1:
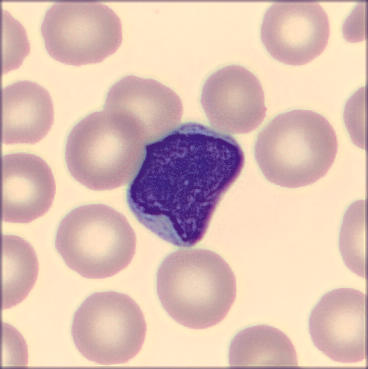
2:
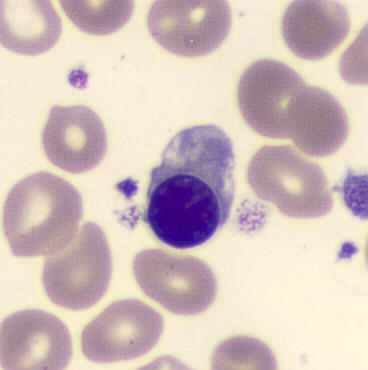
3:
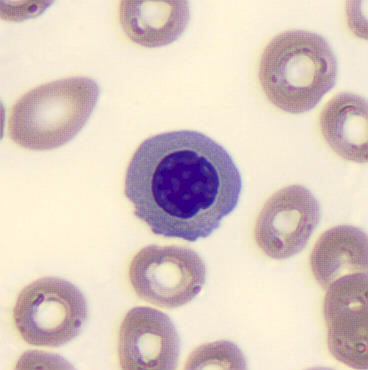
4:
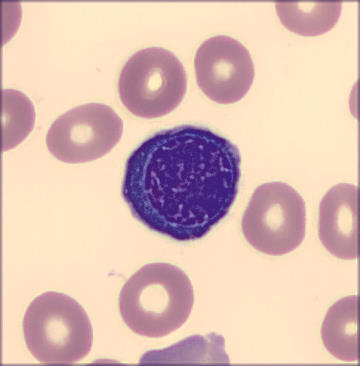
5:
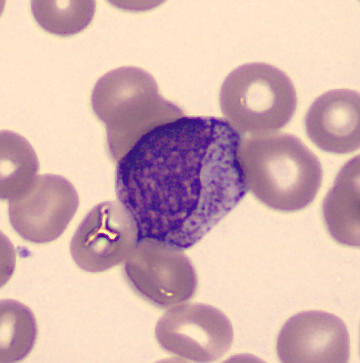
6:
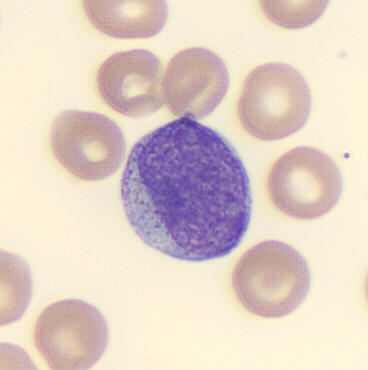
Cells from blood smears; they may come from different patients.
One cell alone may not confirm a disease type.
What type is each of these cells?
1: chronic lymphocytic leukemia cell
2: erythroblast
3: erythroblast
4: erythroblast
5: myelocyte
6: myeloblast